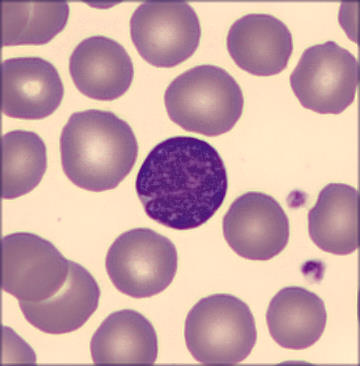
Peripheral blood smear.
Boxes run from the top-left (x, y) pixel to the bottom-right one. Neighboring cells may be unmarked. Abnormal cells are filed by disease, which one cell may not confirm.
(136, 134) to (228, 229): follicular lymphoma cell